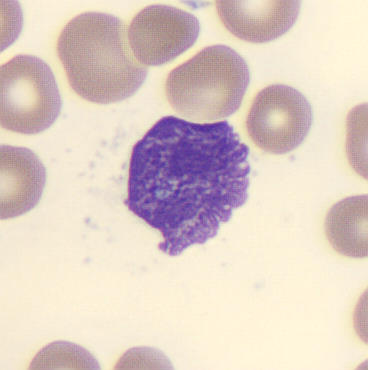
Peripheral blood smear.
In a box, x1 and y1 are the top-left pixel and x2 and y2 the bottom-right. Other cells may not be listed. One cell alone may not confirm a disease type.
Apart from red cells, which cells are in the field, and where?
Lysed cell: x1=124 y1=111 x2=254 y2=258